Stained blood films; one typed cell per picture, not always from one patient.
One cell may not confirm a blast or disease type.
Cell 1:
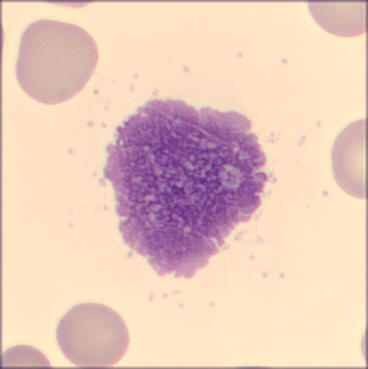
Lysed cell.
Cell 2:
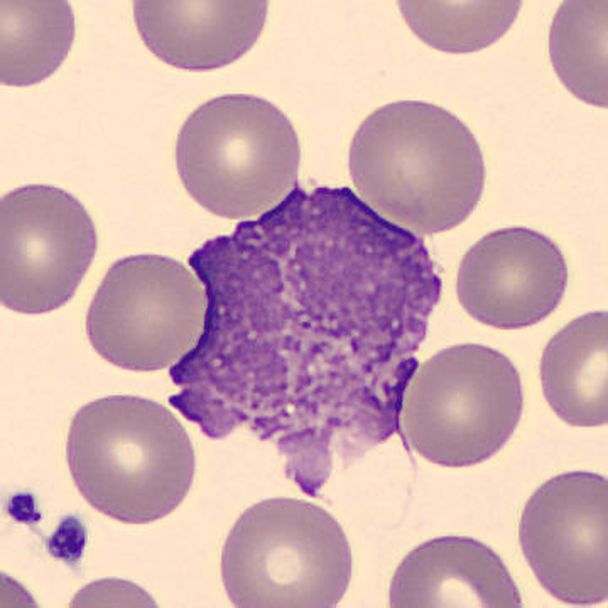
Lysed cell.